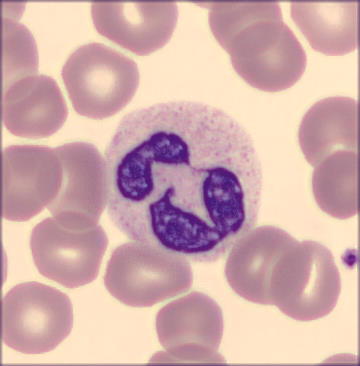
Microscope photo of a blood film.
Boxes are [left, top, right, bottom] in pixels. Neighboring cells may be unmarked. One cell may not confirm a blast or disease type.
[104, 99, 263, 263]: neutrophil